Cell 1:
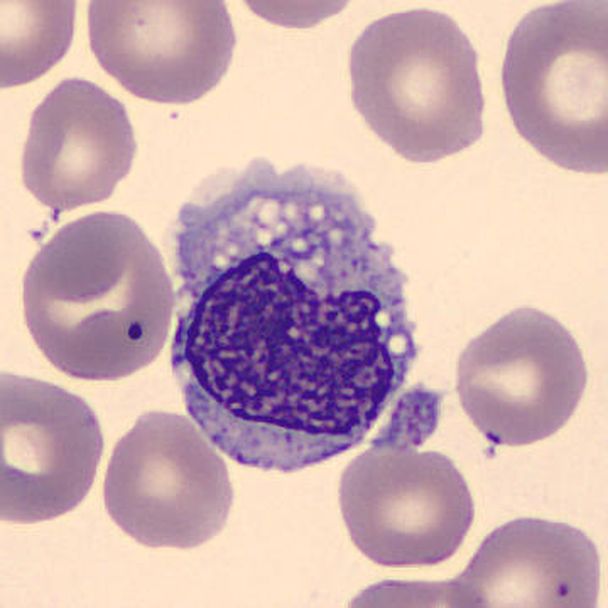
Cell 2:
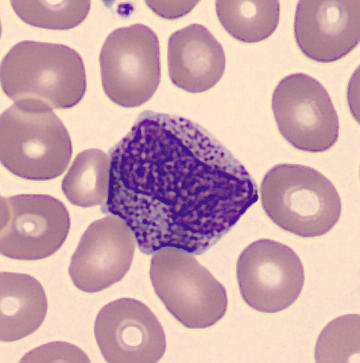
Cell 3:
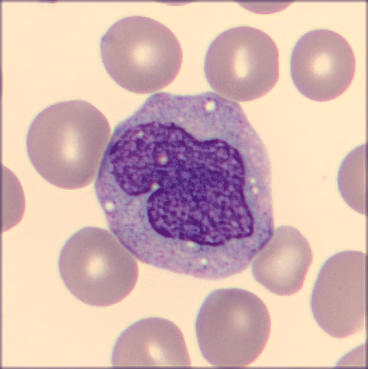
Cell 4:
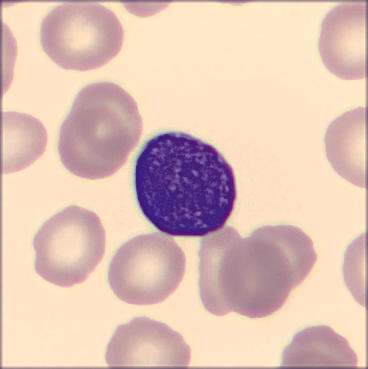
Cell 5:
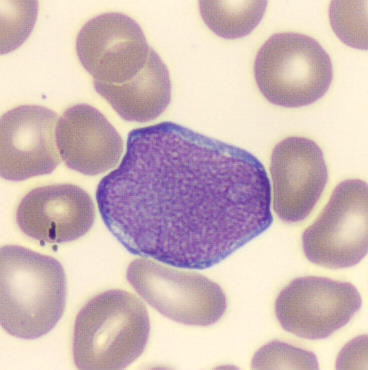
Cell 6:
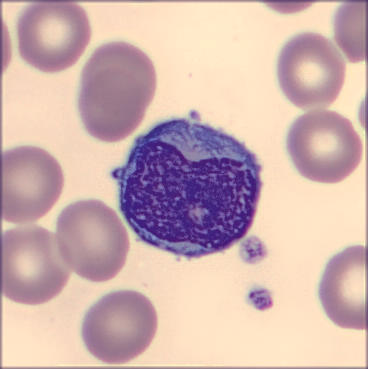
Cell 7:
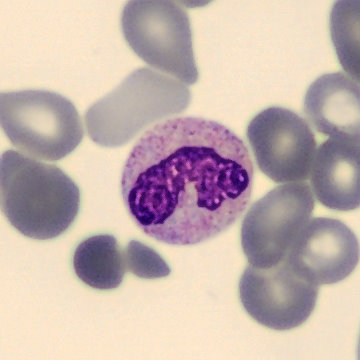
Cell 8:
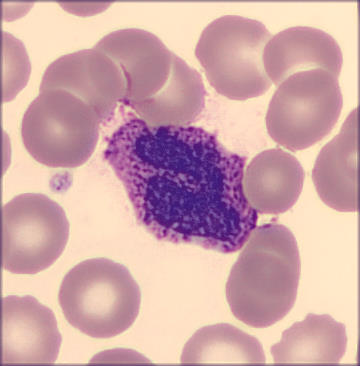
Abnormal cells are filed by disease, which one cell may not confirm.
Stained blood films; one typed cell per picture, not always from one patient.
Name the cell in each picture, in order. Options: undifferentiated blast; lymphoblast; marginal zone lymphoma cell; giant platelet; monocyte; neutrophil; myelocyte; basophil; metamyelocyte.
Cell 1: monocyte
Cell 2: metamyelocyte
Cell 3: monocyte
Cell 4: lymphoblast
Cell 5: undifferentiated blast
Cell 6: lymphoblast
Cell 7: neutrophil
Cell 8: basophil